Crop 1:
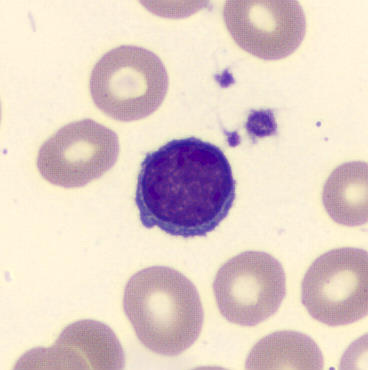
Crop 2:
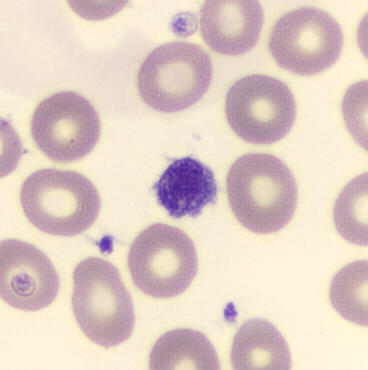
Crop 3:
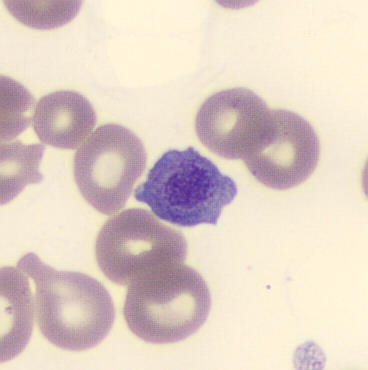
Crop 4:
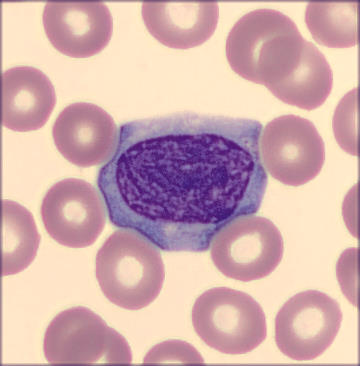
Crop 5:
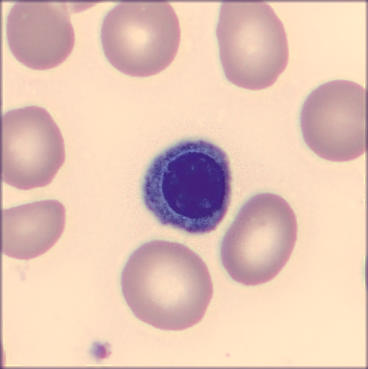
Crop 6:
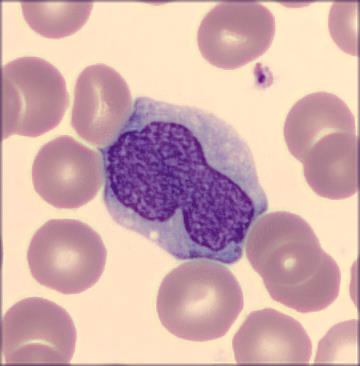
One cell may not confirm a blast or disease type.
Separate pictures from peripheral blood smears.
Crop 1: lymphocyte
Crop 2: giant platelet
Crop 3: giant platelet
Crop 4: hyperbasophilic/activated lymphocyte
Crop 5: erythroblast
Crop 6: monocyte